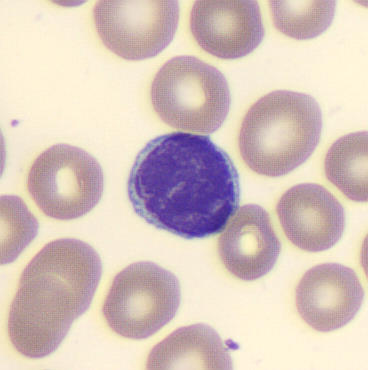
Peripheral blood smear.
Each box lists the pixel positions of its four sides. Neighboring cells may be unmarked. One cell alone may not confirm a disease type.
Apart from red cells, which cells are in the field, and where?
Chronic lymphocytic leukemia cell: left=125, top=128, right=242, bottom=242